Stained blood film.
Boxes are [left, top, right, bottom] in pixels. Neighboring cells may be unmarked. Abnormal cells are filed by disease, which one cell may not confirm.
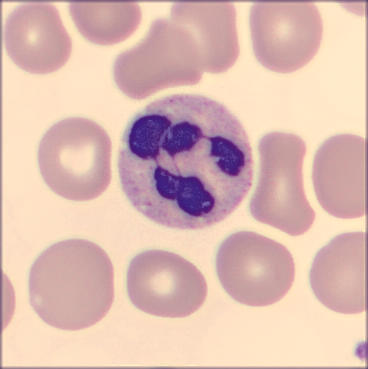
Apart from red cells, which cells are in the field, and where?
Neutrophil: [116, 90, 256, 231]